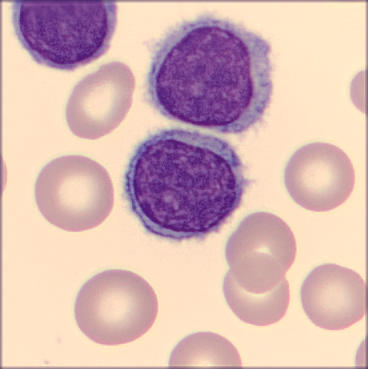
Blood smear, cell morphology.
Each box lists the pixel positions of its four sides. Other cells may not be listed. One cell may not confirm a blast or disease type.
left=4, top=2, right=113, bottom=82: lysed cell
left=123, top=125, right=246, bottom=243: marginal zone lymphoma cell
left=142, top=15, right=268, bottom=133: marginal zone lymphoma cell
3 cells are marked: marginal zone lymphoma cell (2) and lysed cell (1).